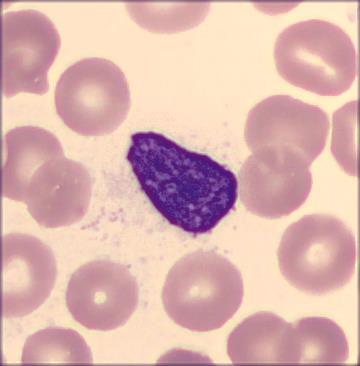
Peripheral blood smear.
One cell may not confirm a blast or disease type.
Lysed cell.